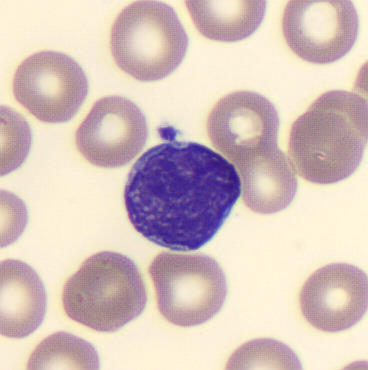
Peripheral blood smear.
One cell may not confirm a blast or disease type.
Cell type: lymphoblast.